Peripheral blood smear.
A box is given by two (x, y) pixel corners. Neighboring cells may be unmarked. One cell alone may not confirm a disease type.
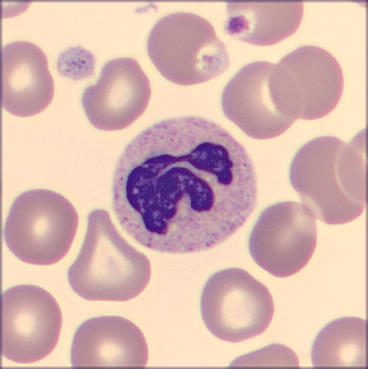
(110, 115)-(259, 257): neutrophil